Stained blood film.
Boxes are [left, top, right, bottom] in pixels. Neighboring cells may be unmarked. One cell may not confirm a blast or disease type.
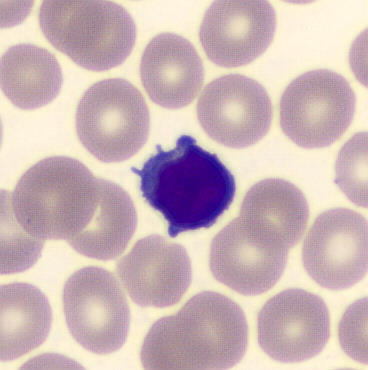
Lymphocyte: [138, 131, 237, 234]